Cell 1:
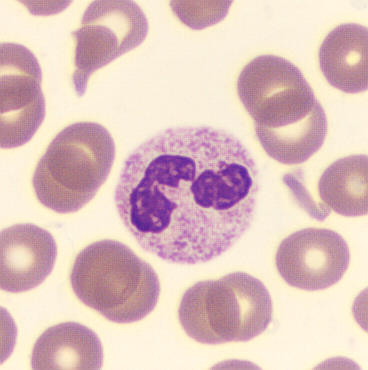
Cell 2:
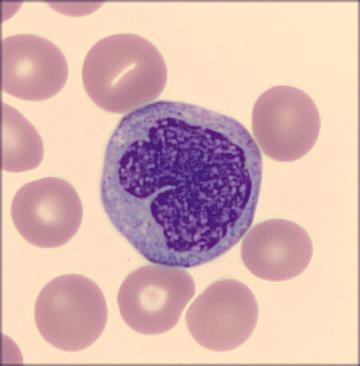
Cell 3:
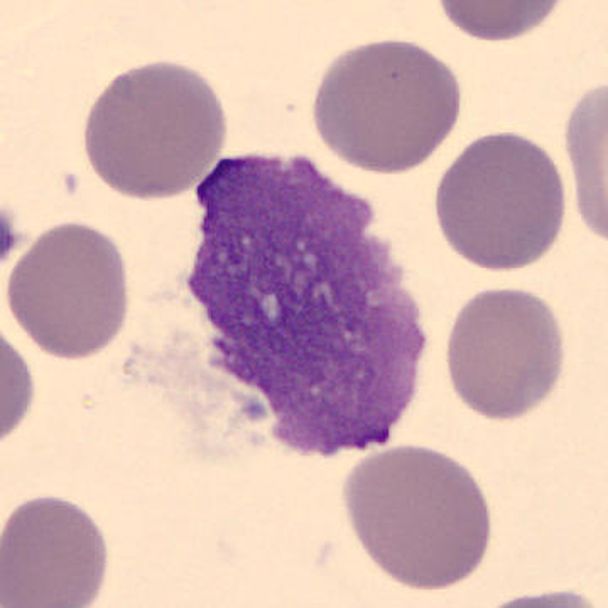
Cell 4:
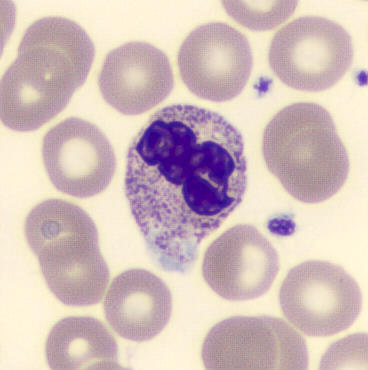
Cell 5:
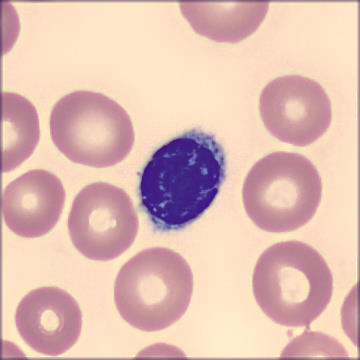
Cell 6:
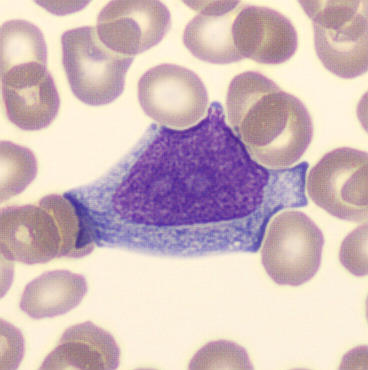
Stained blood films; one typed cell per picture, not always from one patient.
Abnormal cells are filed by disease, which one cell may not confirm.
Cell 1: neutrophil
Cell 2: monocyte
Cell 3: lysed cell
Cell 4: neutrophil
Cell 5: chronic lymphocytic leukemia cell
Cell 6: monoblast